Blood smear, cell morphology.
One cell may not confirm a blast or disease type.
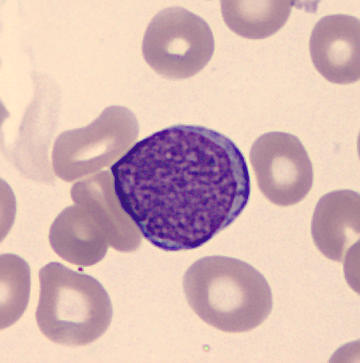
Lymphoblast.